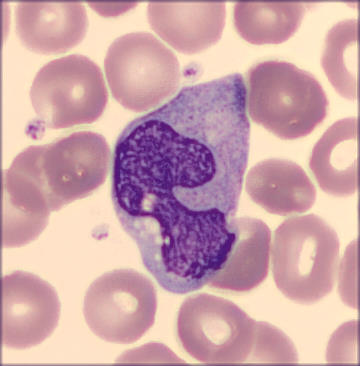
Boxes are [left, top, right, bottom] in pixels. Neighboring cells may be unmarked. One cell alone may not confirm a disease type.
Microscope photo of a blood film.
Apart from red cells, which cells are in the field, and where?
Monocyte: [110, 74, 251, 296]